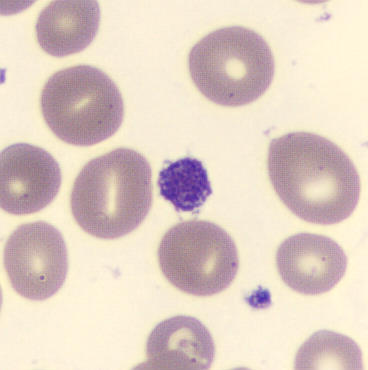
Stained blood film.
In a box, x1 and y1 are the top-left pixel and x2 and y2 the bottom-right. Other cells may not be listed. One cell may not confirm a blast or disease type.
Giant platelet: x1=146 y1=140 x2=240 y2=205